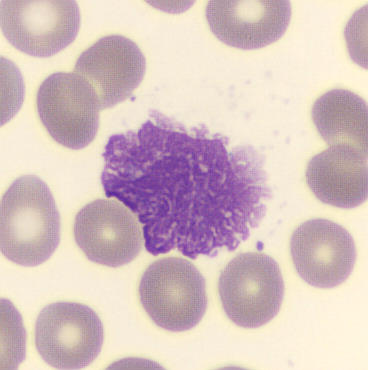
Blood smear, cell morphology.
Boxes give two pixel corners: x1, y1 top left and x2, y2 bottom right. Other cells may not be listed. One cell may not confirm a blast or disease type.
x1=97 y1=106 x2=267 y2=261: lysed cell